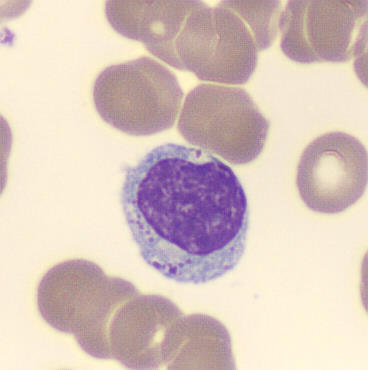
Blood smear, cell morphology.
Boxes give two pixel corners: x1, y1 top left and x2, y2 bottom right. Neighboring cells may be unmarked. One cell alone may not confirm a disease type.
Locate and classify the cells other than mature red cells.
Large granular lymphocyte: x1=117 y1=139 x2=255 y2=288